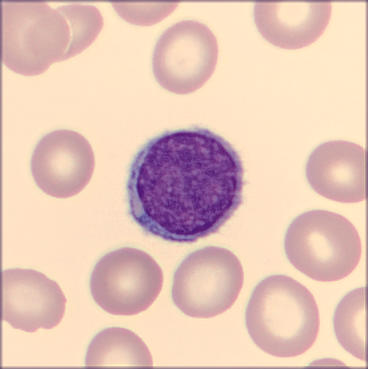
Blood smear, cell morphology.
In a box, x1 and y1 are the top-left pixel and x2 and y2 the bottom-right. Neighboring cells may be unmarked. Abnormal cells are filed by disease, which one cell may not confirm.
Marginal zone lymphoma cell: x1=124 y1=125 x2=245 y2=244